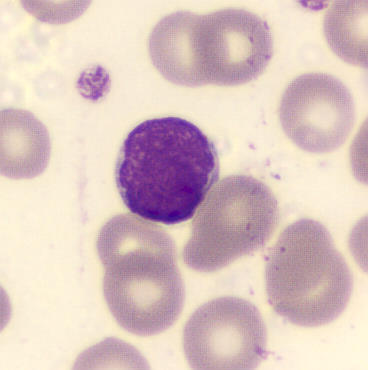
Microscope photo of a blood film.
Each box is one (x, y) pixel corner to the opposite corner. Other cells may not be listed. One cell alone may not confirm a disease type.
(113, 114) to (220, 224): lysed cell